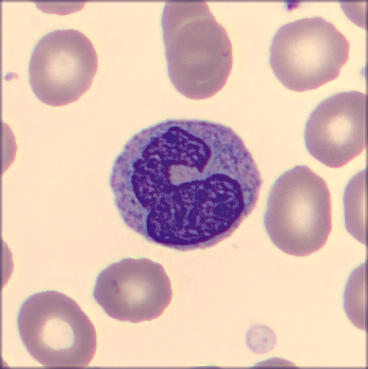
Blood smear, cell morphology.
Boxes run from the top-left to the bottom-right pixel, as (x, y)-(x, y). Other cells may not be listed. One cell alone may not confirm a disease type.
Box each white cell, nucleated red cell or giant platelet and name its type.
Monocyte: (108, 115)-(262, 251)